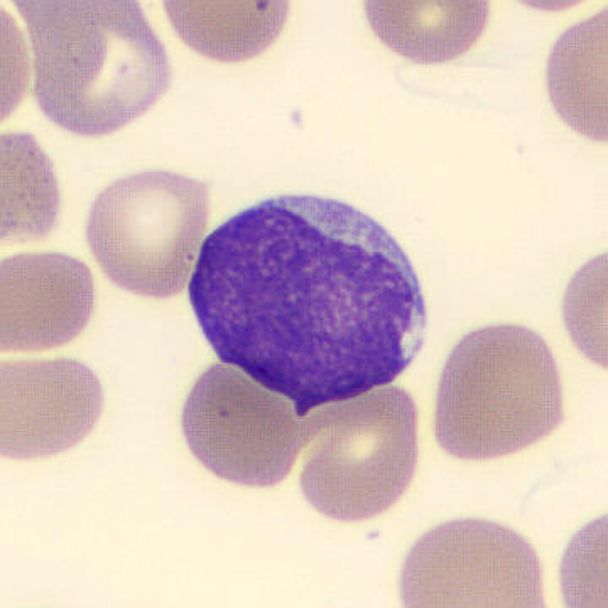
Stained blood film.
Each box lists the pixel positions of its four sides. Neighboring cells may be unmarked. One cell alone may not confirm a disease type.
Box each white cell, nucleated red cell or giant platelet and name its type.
Myeloblast: left=186, top=188, right=431, bottom=427